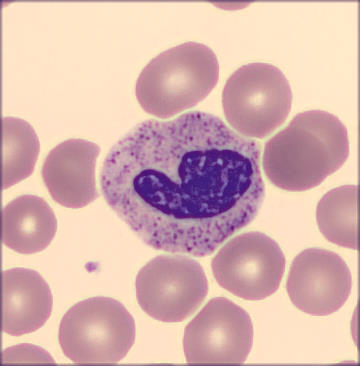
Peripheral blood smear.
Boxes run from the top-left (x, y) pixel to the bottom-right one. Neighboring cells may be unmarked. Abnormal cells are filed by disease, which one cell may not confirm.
Neutrophil: (98, 109) to (266, 258)